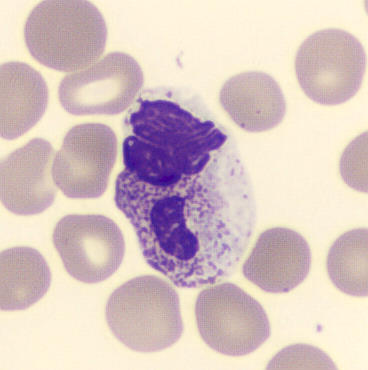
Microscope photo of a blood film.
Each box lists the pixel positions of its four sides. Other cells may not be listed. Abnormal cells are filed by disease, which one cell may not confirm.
Neutrophil: left=113, top=87, right=257, bottom=292